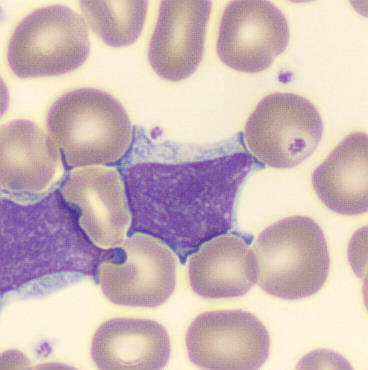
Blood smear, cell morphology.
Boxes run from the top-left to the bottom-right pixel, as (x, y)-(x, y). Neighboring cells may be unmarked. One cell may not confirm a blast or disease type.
Hyperbasophilic/activated lymphocyte: (0, 186)-(100, 304)
Hyperbasophilic/activated lymphocyte: (112, 122)-(258, 259)